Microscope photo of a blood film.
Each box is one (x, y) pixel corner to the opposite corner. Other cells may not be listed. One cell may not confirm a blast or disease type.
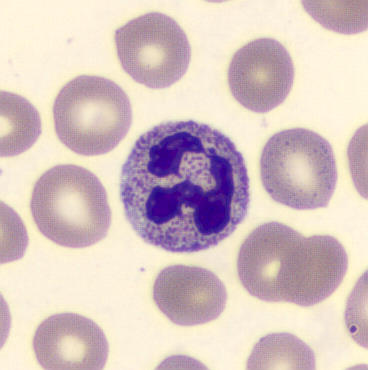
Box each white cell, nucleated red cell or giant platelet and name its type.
Neutrophil: (117, 117) to (255, 256)